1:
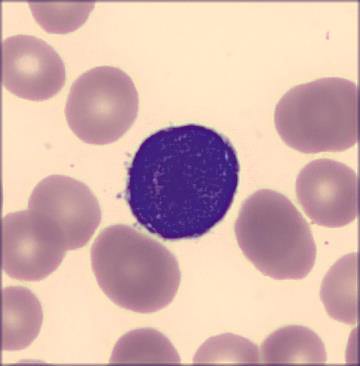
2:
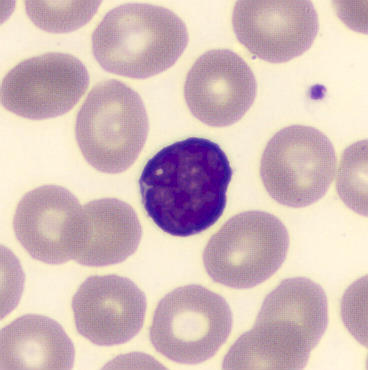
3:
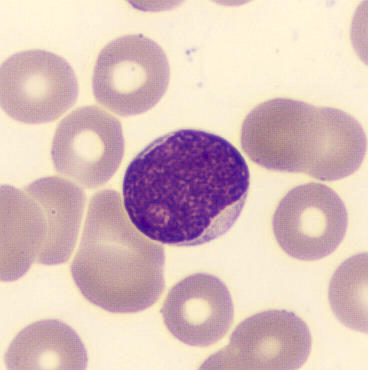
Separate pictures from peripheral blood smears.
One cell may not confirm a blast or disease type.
1: acute promyelocytic leukemia (AML-M3) cell
2: follicular lymphoma cell
3: myeloblast